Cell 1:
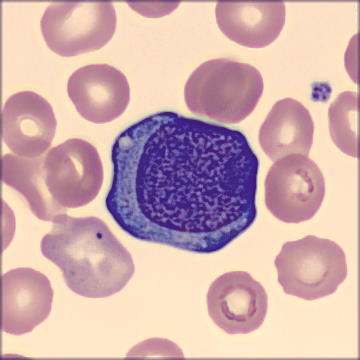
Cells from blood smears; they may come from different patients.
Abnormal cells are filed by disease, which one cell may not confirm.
Lymphoblast.
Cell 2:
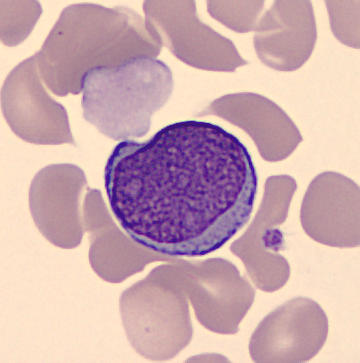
Myeloblast.
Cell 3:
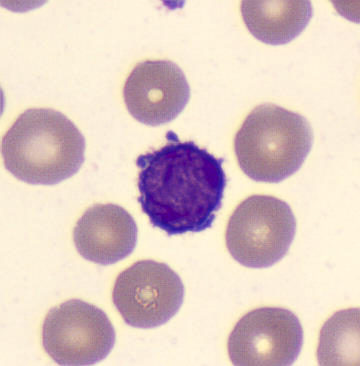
Lymphocyte.